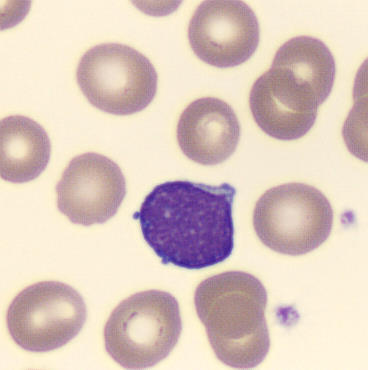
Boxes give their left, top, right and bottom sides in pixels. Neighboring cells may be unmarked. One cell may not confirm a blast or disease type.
Blood smear, cell morphology.
left=136, top=175, right=238, bottom=271: lymphoblast